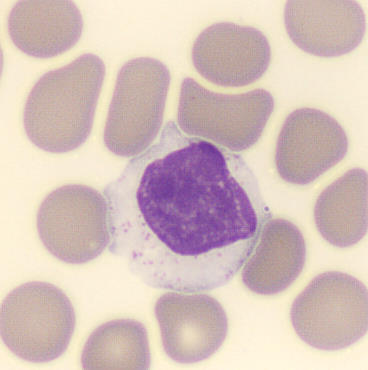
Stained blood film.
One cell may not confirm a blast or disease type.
Large granular lymphocyte.